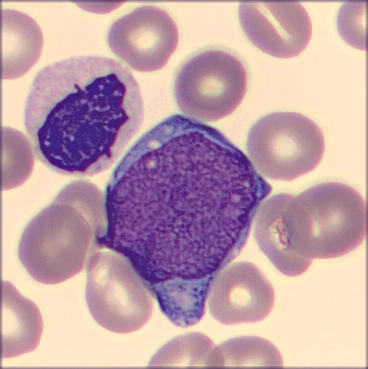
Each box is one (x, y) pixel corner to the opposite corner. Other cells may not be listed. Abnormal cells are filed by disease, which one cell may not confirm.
Stained blood film.
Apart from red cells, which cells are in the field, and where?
Neutrophil: (30, 56) to (139, 172)
Myeloblast: (100, 114) to (265, 323)